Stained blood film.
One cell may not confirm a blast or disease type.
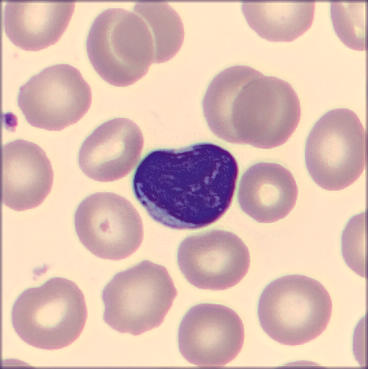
Cell type: chronic lymphocytic leukemia cell.